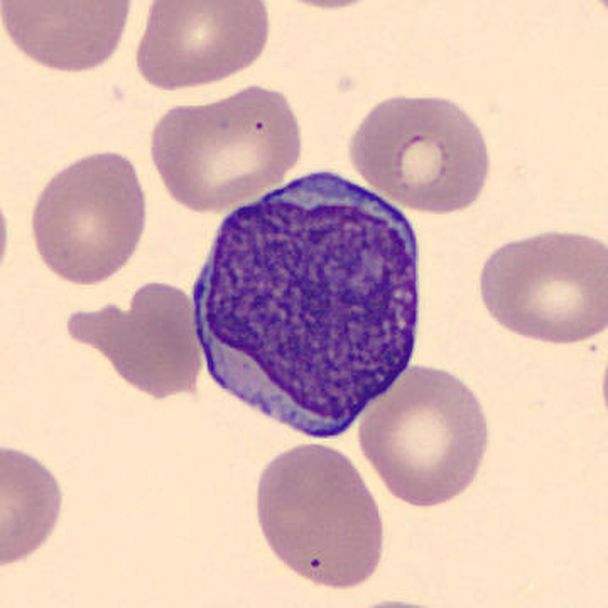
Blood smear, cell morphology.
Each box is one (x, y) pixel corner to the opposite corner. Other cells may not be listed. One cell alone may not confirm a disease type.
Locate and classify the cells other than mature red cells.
Hyperbasophilic/activated lymphocyte: (191, 171) to (425, 437)